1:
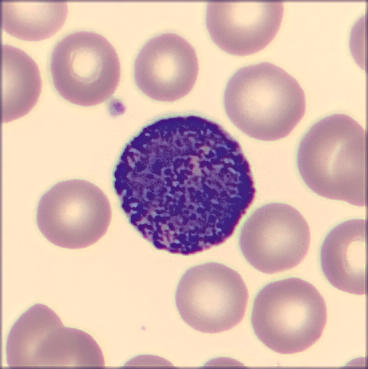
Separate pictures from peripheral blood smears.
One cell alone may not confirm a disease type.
Basophil.
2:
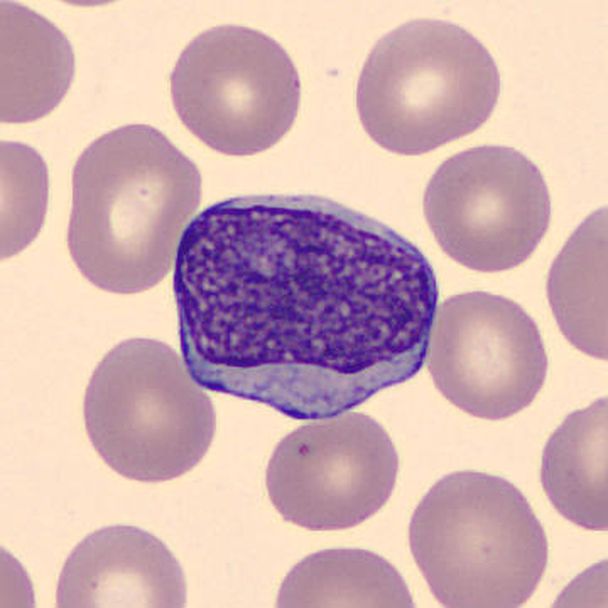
Hyperbasophilic/activated lymphocyte.
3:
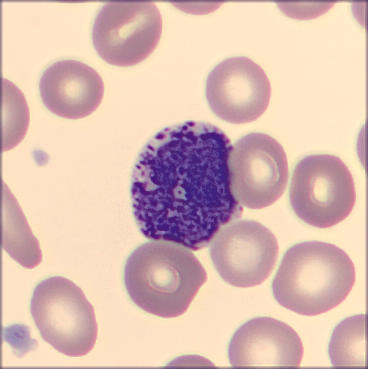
Basophil.